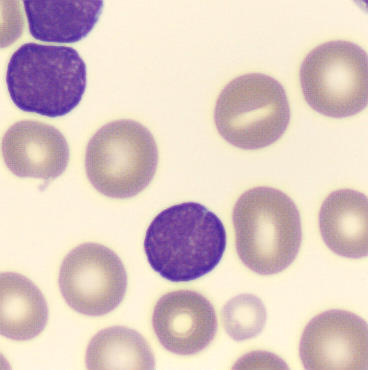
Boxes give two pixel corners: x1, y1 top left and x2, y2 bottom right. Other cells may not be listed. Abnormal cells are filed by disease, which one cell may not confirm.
Stained blood film.
Follicular lymphoma cell: x1=2 y1=42 x2=90 y2=118
Follicular lymphoma cell: x1=142 y1=198 x2=227 y2=284